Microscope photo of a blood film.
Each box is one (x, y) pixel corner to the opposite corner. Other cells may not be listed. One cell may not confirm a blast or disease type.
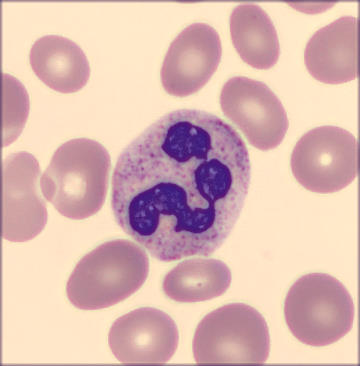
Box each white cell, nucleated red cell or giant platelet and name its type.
Neutrophil: (110, 108) to (252, 262)